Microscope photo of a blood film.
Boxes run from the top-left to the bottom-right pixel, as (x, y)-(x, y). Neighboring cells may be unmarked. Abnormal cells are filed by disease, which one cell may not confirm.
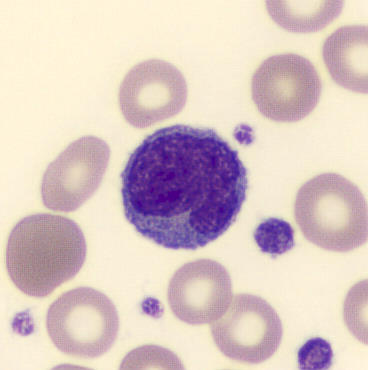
(117, 122)-(251, 253): monocyte